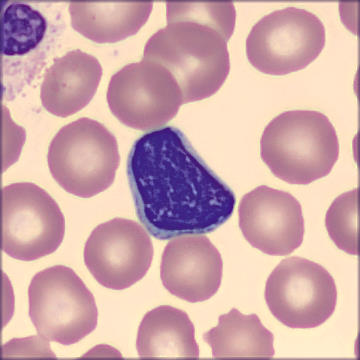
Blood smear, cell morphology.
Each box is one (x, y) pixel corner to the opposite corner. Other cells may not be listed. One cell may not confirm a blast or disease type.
Neutrophil: (0, 0) to (65, 104)
Chronic lymphocytic leukemia cell: (126, 124) to (236, 241)